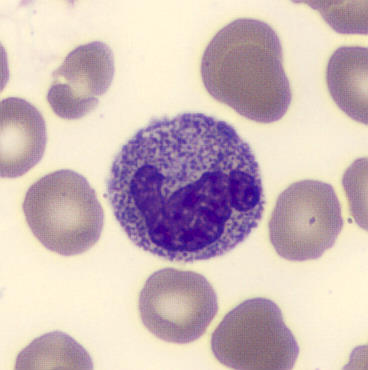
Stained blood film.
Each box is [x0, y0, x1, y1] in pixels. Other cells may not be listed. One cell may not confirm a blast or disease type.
[103, 109, 268, 265]: neutrophil